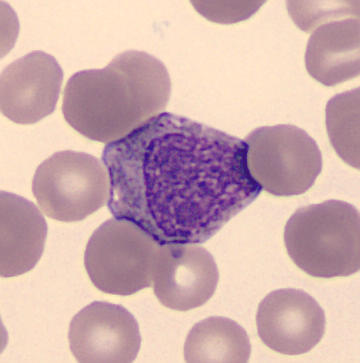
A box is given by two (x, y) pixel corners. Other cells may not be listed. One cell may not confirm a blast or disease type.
Peripheral blood smear.
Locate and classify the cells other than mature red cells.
Myelocyte: (99, 108)-(260, 245)